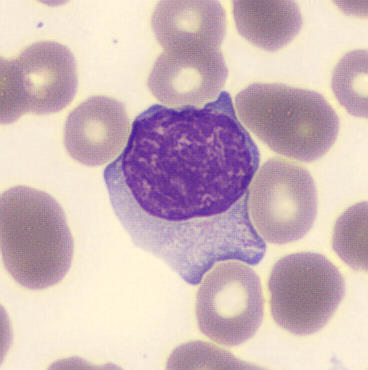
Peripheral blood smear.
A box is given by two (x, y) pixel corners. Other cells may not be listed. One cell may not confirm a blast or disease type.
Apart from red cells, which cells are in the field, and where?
Hyperbasophilic/activated lymphocyte: (101, 95)-(267, 286)